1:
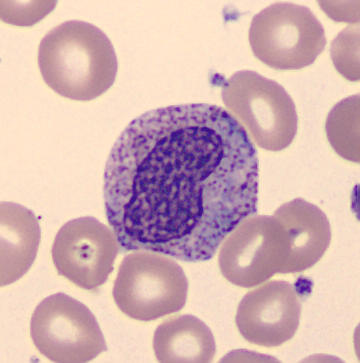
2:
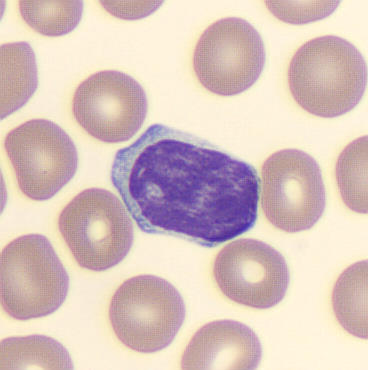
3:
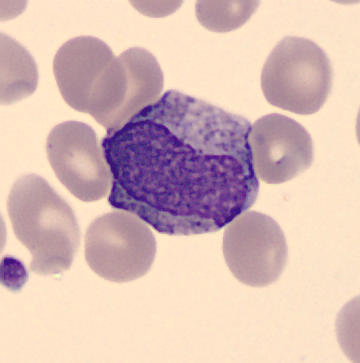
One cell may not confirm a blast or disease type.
Cells from blood smears; they may come from different patients.
1: metamyelocyte
2: chronic lymphocytic leukemia cell
3: myelocyte